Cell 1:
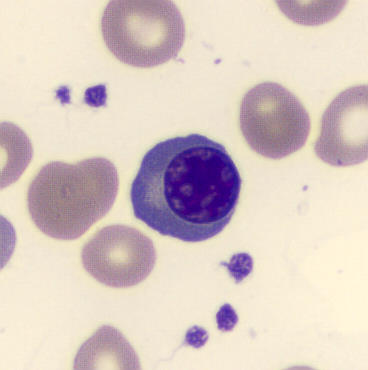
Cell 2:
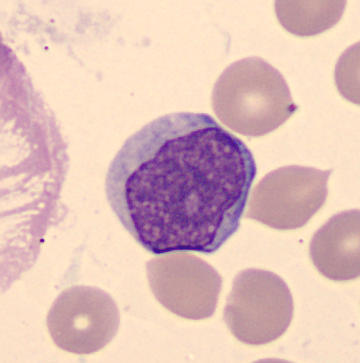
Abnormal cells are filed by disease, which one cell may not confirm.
Separate pictures from peripheral blood smears.
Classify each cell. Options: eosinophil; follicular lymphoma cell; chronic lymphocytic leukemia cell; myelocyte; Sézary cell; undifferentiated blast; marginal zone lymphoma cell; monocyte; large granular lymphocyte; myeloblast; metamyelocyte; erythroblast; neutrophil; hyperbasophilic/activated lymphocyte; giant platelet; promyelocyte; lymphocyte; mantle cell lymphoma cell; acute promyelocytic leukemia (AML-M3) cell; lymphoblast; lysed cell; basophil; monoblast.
Cell 1: erythroblast
Cell 2: mantle cell lymphoma cell